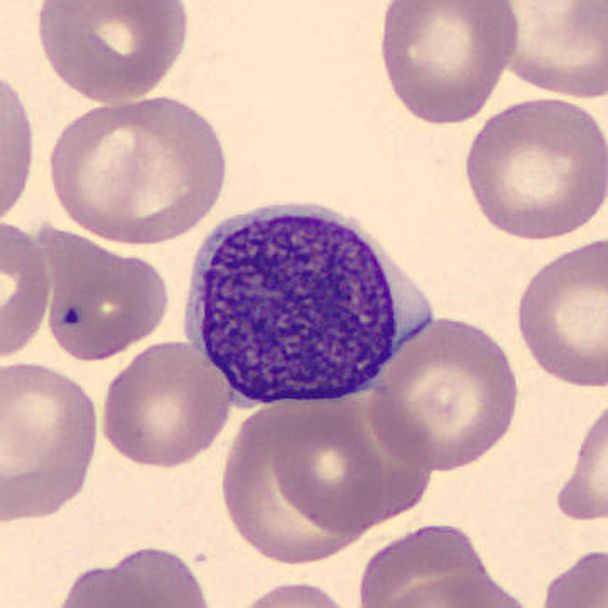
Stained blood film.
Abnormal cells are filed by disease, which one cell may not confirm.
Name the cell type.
This is a myeloblast.